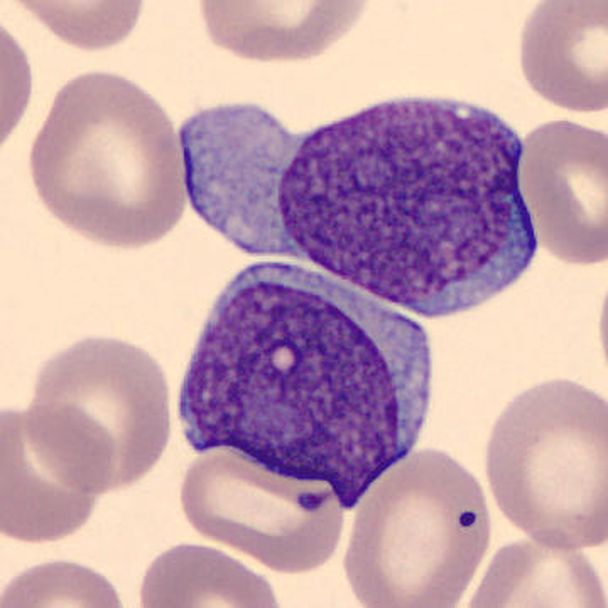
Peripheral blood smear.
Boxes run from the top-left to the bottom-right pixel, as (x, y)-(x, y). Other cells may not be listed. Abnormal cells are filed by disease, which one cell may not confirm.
(174, 258)-(431, 528): myeloblast
(277, 94)-(541, 318): myeloblast